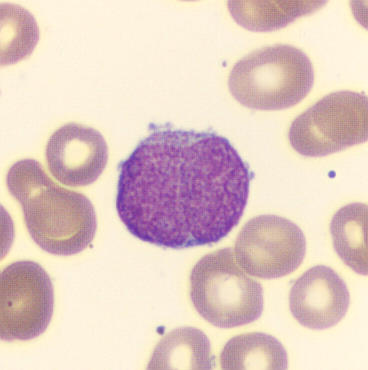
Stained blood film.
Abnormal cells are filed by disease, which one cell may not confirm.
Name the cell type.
The cell is an acute promyelocytic leukemia (AML-M3) cell.